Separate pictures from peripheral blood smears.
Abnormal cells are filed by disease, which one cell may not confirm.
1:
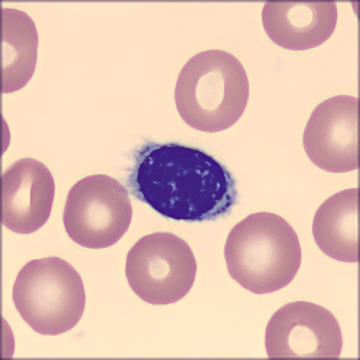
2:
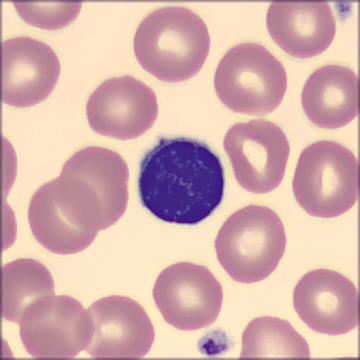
1: chronic lymphocytic leukemia cell
2: chronic lymphocytic leukemia cell